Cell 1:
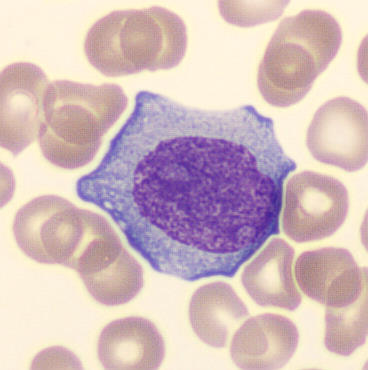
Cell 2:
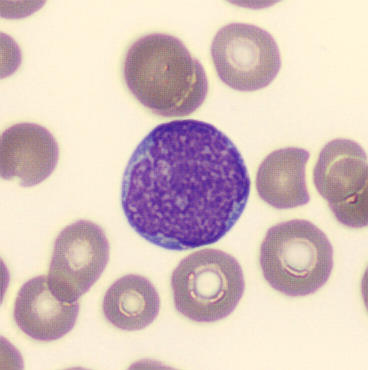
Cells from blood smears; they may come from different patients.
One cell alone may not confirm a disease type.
Cell 1: monoblast
Cell 2: lymphoblast